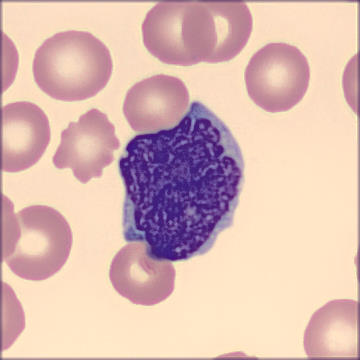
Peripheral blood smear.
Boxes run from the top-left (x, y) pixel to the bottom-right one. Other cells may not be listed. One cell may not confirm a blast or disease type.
(118, 102) to (248, 262): undifferentiated blast